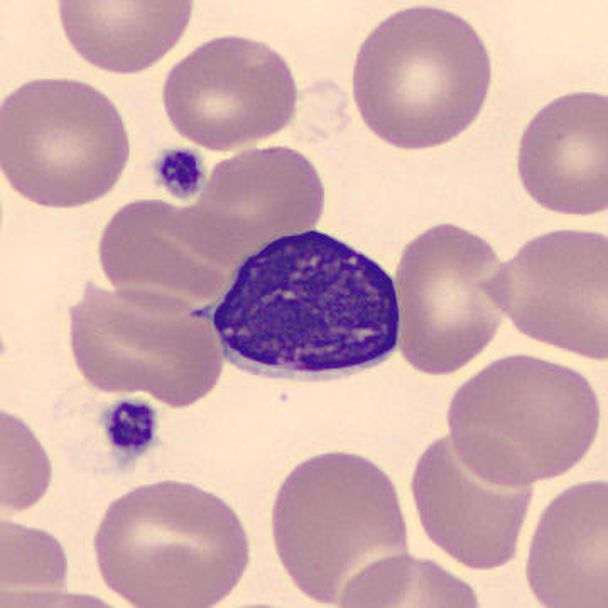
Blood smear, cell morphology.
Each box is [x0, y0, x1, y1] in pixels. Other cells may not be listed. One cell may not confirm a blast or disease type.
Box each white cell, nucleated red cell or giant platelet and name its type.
Chronic lymphocytic leukemia cell: [214, 226, 400, 383]